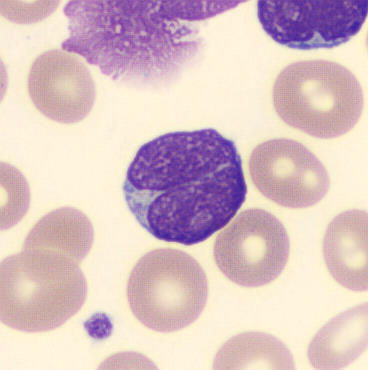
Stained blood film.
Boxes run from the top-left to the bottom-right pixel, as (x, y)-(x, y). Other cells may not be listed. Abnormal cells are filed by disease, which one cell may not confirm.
(54, 0)-(219, 77): chronic lymphocytic leukemia cell
(121, 125)-(248, 246): mantle cell lymphoma cell